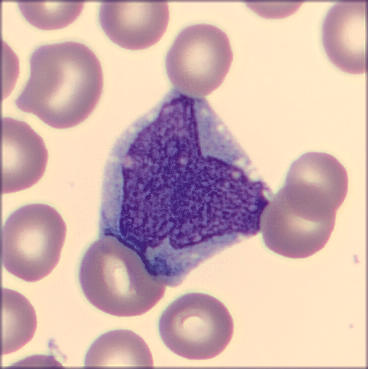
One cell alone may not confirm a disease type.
Microscope photo of a blood film.
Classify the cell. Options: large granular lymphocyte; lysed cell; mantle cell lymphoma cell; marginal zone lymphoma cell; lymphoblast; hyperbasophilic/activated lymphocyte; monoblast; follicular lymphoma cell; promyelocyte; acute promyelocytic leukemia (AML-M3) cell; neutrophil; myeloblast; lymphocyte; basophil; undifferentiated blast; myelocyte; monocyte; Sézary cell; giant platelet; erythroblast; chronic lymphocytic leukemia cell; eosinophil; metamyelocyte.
Monoblast.